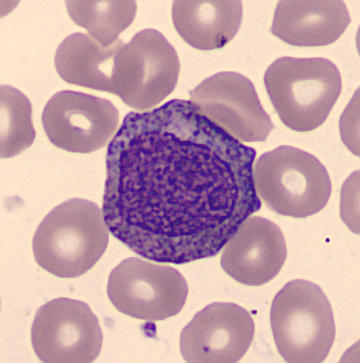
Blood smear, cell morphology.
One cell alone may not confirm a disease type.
This is a promyelocyte.